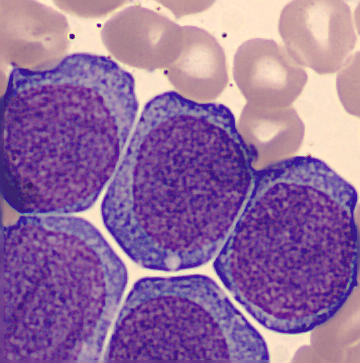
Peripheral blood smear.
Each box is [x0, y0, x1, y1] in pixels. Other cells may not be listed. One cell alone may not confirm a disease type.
Monoblast: [0, 51, 140, 215]
Monoblast: [99, 89, 256, 272]
Monoblast: [211, 154, 359, 335]
3 cells are marked: monoblast (3).